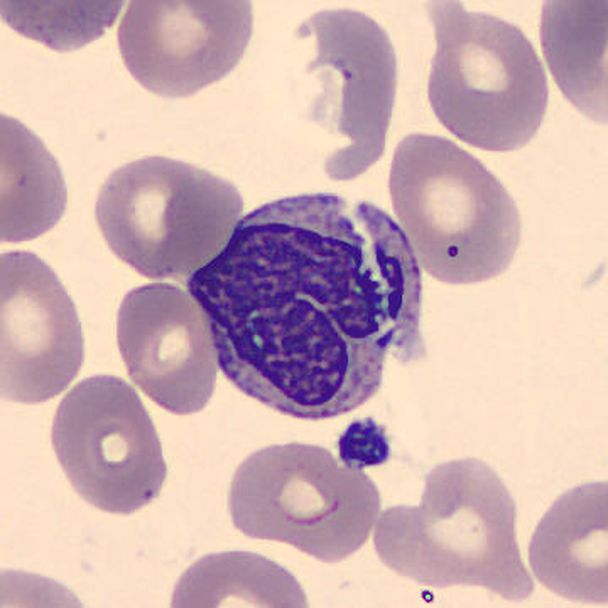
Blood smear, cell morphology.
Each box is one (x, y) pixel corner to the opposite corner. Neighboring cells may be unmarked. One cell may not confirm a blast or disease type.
Metamyelocyte: (188, 193) to (425, 424)